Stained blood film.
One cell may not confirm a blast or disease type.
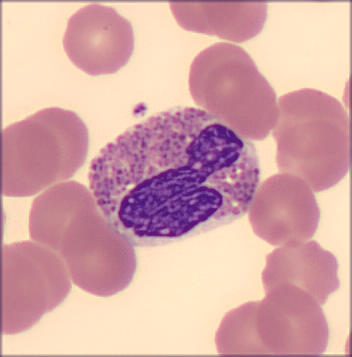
The cell is an eosinophil.